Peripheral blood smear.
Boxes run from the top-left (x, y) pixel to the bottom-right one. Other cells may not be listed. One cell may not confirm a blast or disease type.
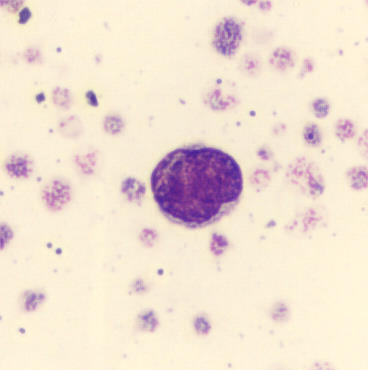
(148, 140) to (245, 229): Sézary cell